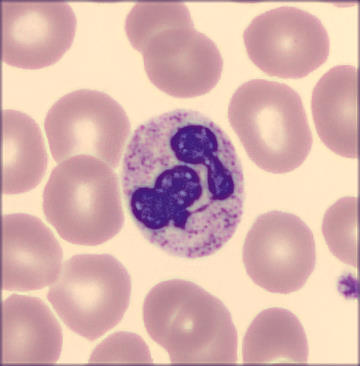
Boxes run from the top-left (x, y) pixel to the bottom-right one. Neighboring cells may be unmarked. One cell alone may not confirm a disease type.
Stained blood film.
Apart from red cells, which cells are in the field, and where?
Neutrophil: (121, 106) to (246, 260)